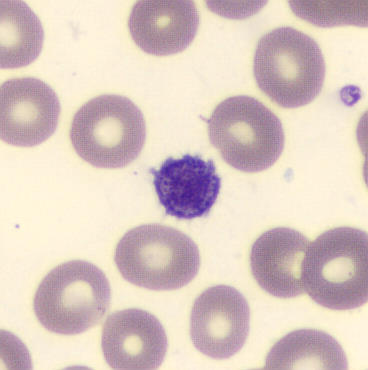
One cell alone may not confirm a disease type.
Peripheral blood smear.
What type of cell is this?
This is a giant platelet.